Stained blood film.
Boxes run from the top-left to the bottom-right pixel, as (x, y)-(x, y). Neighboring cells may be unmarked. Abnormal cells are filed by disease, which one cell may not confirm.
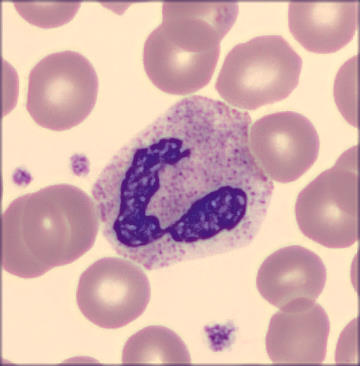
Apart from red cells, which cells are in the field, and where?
Neutrophil: (91, 94)-(273, 272)